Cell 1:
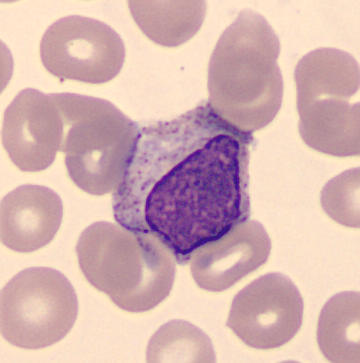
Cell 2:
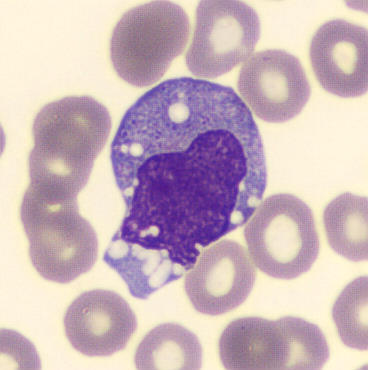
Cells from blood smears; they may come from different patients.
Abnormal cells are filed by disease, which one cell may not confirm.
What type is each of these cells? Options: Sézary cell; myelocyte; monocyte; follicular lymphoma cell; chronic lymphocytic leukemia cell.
Cell 1: myelocyte
Cell 2: monocyte